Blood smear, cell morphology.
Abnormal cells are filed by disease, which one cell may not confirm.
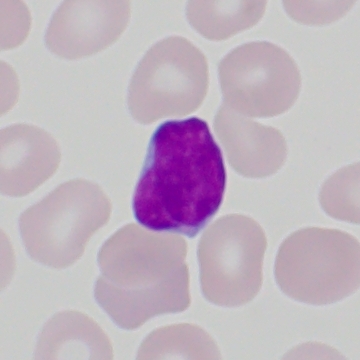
Follicular lymphoma cell.